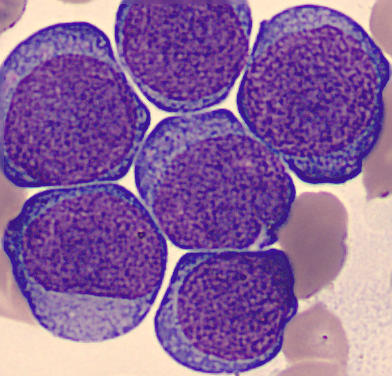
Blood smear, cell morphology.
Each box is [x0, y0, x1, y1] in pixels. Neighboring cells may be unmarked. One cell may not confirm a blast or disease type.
Monoblast: [0, 15, 132, 166]
Monoblast: [0, 183, 170, 340]
Monoblast: [133, 107, 296, 252]
Monoblast: [153, 249, 297, 374]
Monoblast: [237, 1, 390, 189]
5 cells are marked: monoblast (5).